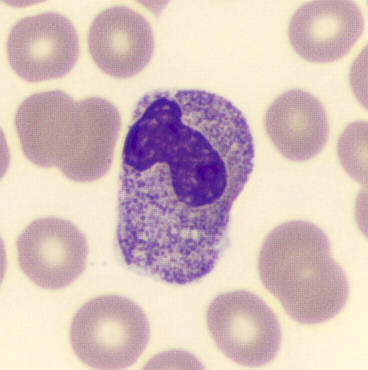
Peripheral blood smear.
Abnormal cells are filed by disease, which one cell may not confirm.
Neutrophil.